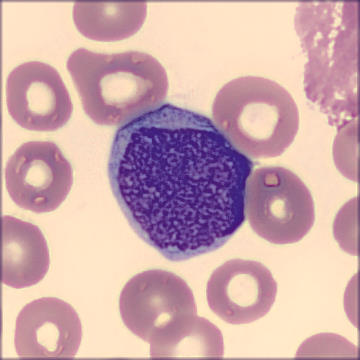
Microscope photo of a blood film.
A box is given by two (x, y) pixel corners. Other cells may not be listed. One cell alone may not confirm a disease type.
Undifferentiated blast: (105, 103)-(254, 261)